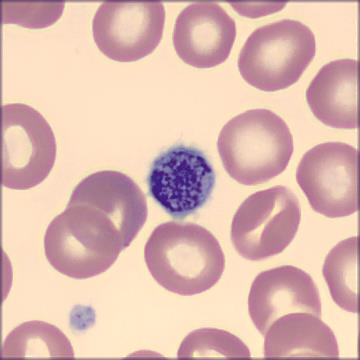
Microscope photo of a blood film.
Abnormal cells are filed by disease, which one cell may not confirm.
Classified as a giant platelet.